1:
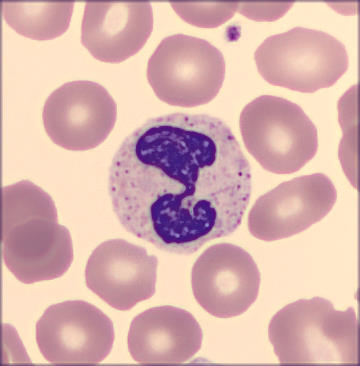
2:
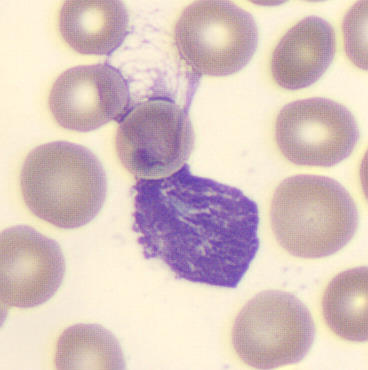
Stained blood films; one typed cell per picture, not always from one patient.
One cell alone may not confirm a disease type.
1: neutrophil
2: lysed cell